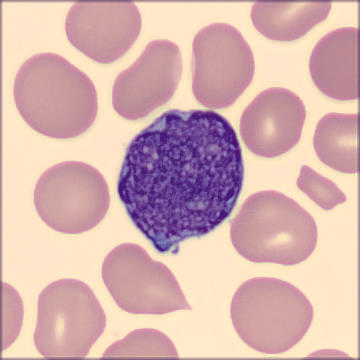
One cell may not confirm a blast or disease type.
Stained blood film.
Undifferentiated blast.